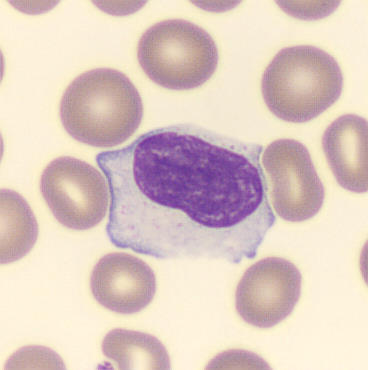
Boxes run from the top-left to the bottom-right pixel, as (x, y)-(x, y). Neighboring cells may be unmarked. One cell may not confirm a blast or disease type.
Peripheral blood smear.
Large granular lymphocyte: (94, 120)-(278, 265)